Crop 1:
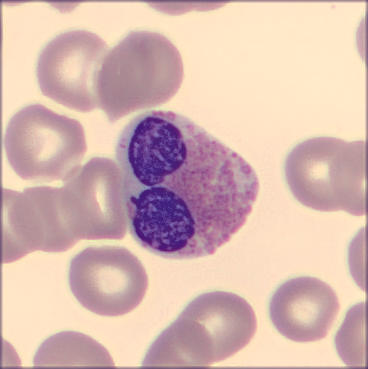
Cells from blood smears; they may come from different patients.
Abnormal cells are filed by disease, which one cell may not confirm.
Eosinophil.
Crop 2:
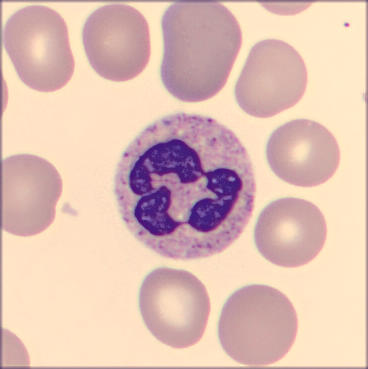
Neutrophil.
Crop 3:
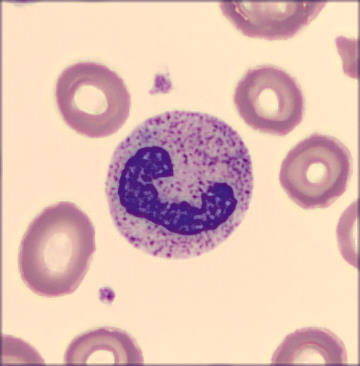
Neutrophil.
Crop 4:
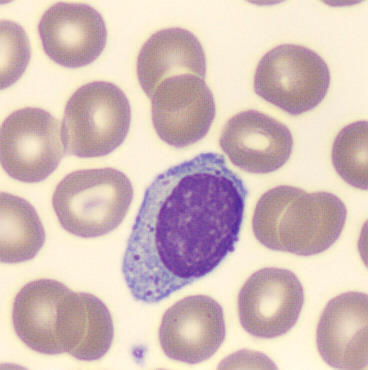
Large granular lymphocyte.
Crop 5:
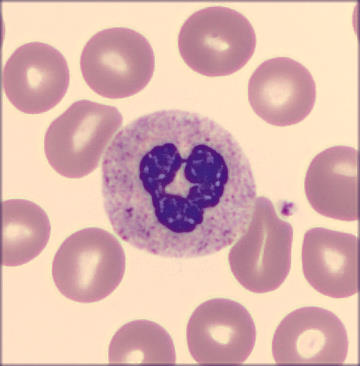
Neutrophil.
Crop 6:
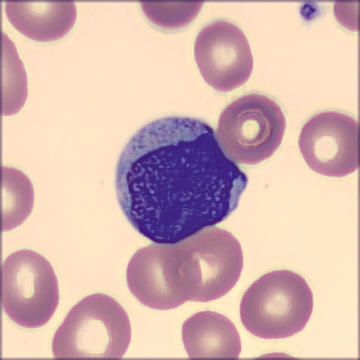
Myeloblast.